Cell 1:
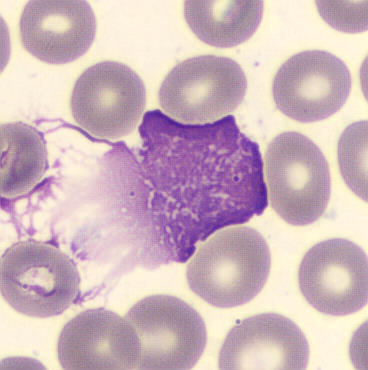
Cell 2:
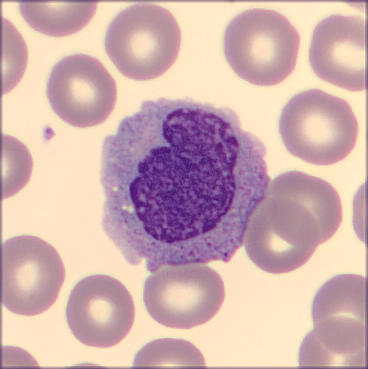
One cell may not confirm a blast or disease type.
Stained blood films; one typed cell per picture, not always from one patient.
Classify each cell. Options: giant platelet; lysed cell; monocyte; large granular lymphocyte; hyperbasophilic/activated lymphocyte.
Cell 1: lysed cell
Cell 2: monocyte